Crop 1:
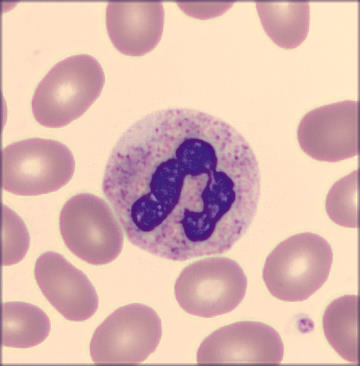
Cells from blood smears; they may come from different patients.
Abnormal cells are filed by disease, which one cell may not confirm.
Neutrophil.
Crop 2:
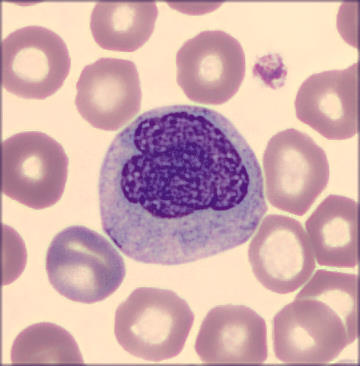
Monocyte.
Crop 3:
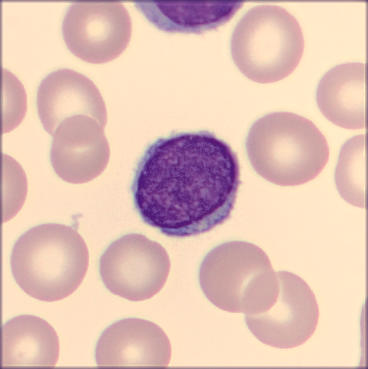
Marginal zone lymphoma cell.
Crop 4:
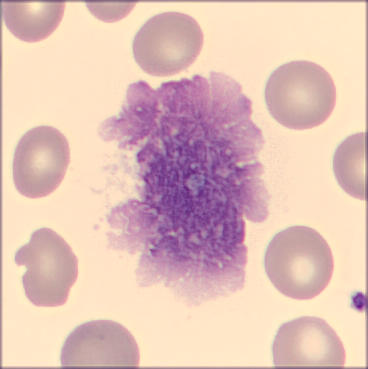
Lysed cell.
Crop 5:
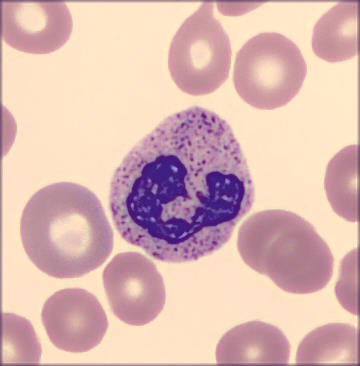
Neutrophil.
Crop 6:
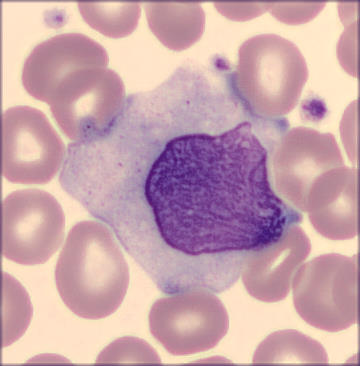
Monocyte.
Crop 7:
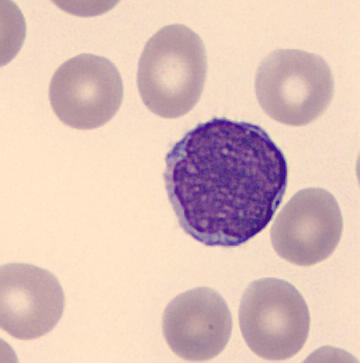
Mantle cell lymphoma cell.
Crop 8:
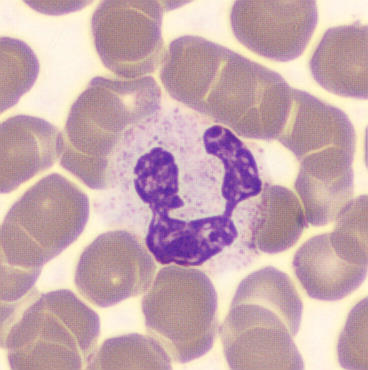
Neutrophil.